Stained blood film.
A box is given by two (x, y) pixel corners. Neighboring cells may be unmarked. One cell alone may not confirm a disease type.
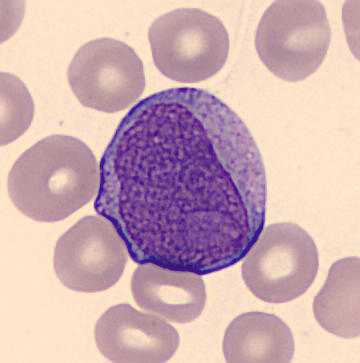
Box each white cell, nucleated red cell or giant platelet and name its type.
Monoblast: (94, 85)-(269, 276)